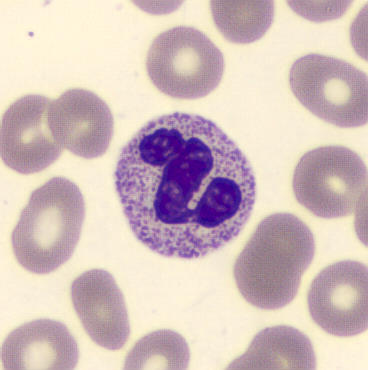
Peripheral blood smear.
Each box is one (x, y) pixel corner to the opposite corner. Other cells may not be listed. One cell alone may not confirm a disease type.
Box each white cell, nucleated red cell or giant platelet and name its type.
Neutrophil: (112, 106) to (258, 260)